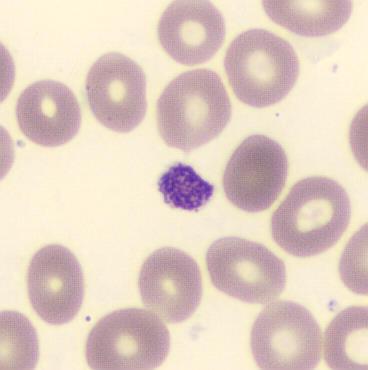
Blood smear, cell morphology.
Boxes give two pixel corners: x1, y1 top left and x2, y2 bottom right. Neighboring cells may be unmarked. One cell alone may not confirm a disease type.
Giant platelet: x1=146 y1=154 x2=223 y2=226